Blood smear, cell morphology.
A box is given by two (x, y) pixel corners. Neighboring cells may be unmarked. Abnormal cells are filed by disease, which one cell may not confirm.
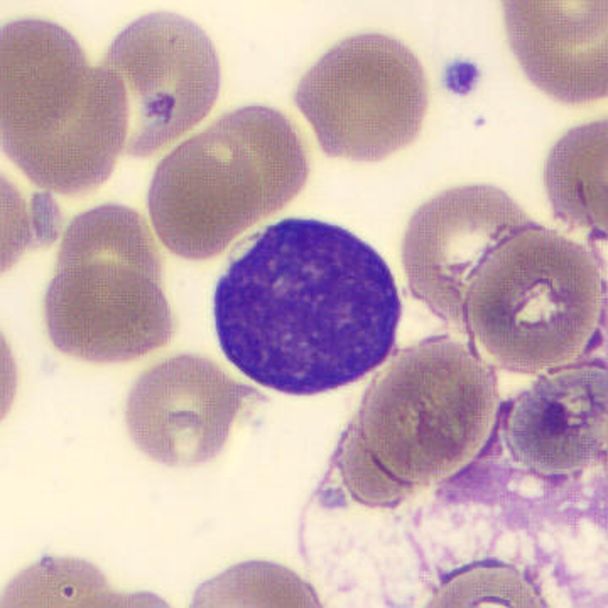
Undifferentiated blast: (211, 213)-(403, 397)